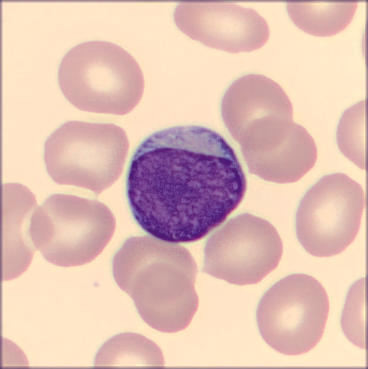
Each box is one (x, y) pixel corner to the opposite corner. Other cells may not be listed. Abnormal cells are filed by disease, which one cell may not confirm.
Stained blood film.
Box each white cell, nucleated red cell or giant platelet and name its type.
Lymphocyte: (124, 123) to (246, 243)